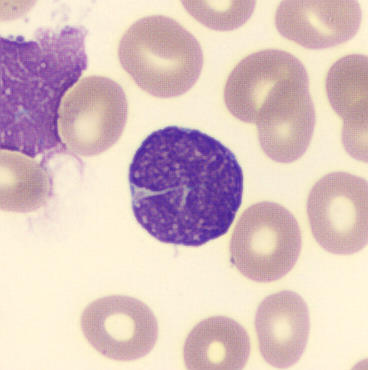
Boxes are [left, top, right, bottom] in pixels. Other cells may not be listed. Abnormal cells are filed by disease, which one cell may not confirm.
Blood smear, cell morphology.
[9, 19, 106, 151]: lysed cell
[126, 123, 246, 250]: mantle cell lymphoma cell